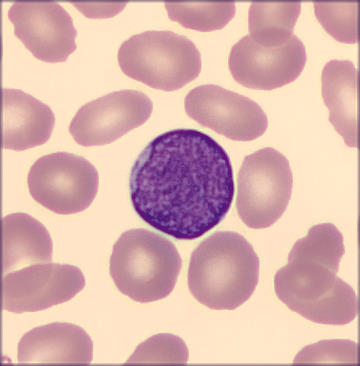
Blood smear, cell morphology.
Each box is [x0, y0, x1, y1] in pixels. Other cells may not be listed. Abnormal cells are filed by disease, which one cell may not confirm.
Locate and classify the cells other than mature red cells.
Lymphoblast: [126, 125, 235, 241]